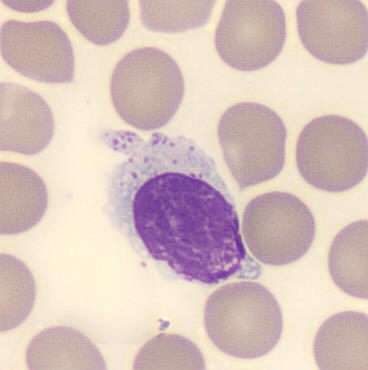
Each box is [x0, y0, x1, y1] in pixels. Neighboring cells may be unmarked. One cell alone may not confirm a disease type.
Blood smear, cell morphology.
Large granular lymphocyte: [107, 131, 247, 288]